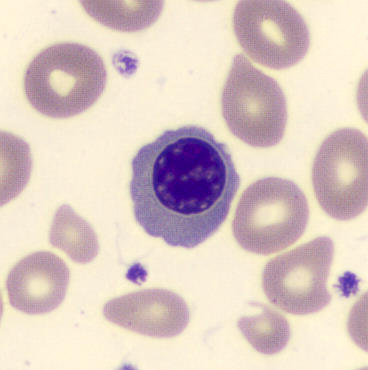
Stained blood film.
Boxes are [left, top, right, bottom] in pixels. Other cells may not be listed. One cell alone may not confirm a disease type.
Erythroblast: [128, 122, 241, 249]